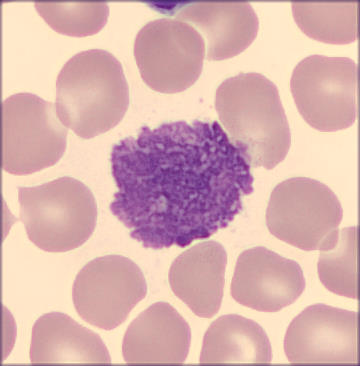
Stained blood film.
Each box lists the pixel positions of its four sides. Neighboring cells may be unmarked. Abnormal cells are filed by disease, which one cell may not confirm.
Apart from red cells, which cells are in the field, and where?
Lysed cell: left=107, top=117, right=252, bottom=251